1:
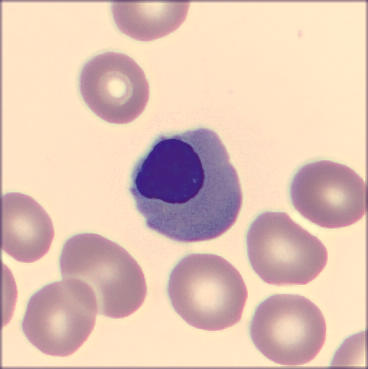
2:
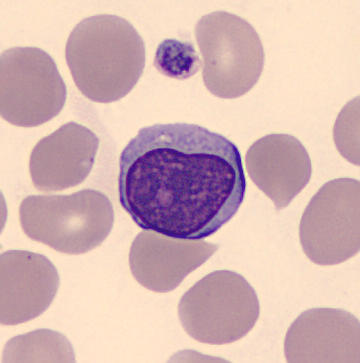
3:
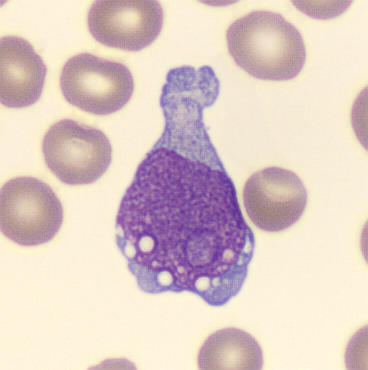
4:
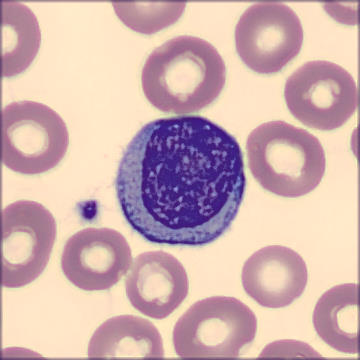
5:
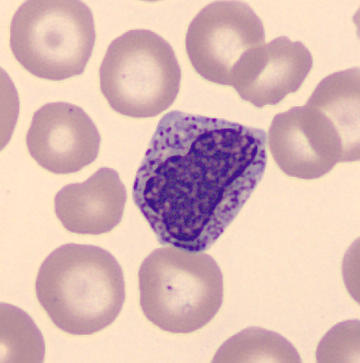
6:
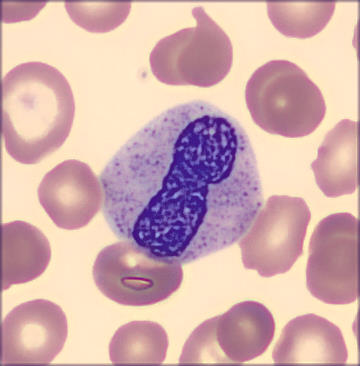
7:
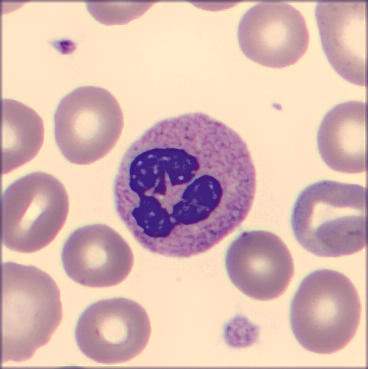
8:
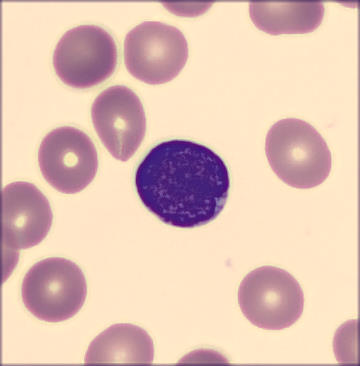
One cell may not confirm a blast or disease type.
Cells from blood smears; they may come from different patients.
1: erythroblast
2: hyperbasophilic/activated lymphocyte
3: undifferentiated blast
4: mantle cell lymphoma cell
5: metamyelocyte
6: metamyelocyte
7: neutrophil
8: follicular lymphoma cell